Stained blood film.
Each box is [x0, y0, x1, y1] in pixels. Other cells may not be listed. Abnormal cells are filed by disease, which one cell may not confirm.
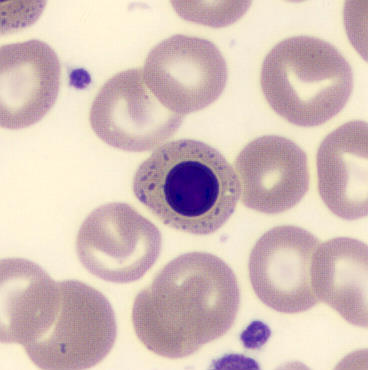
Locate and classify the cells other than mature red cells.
Erythroblast: [133, 136, 241, 237]